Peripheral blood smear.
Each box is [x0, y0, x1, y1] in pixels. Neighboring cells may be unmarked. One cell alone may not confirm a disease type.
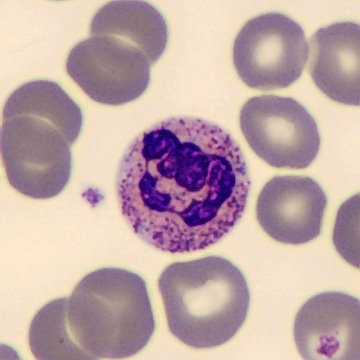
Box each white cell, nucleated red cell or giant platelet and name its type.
Neutrophil: [114, 114, 254, 256]